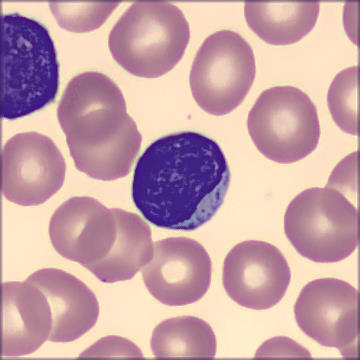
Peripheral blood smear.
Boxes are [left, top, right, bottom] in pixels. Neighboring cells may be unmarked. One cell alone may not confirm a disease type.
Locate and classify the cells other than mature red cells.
Chronic lymphocytic leukemia cell: [0, 7, 60, 120]
Chronic lymphocytic leukemia cell: [130, 129, 232, 231]